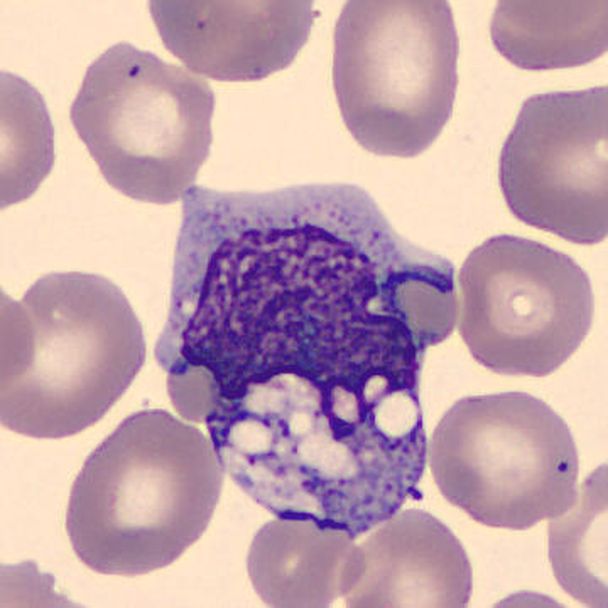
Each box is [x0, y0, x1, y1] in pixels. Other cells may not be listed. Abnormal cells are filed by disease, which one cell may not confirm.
Microscope photo of a blood film.
[153, 169, 453, 538]: monocyte